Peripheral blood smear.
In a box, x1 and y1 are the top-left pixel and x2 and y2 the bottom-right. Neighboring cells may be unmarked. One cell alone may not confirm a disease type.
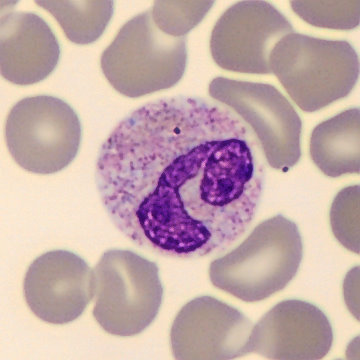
x1=94 y1=91 x2=266 y2=261: neutrophil